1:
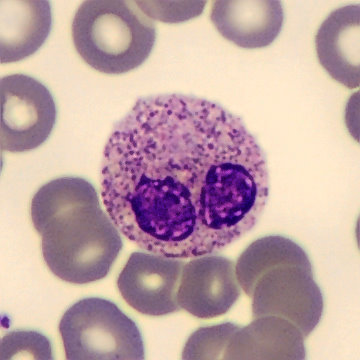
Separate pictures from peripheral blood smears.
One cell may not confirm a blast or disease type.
Neutrophil.
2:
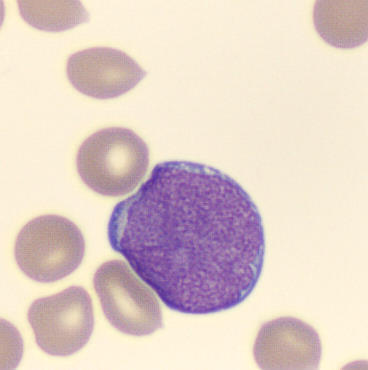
Undifferentiated blast.
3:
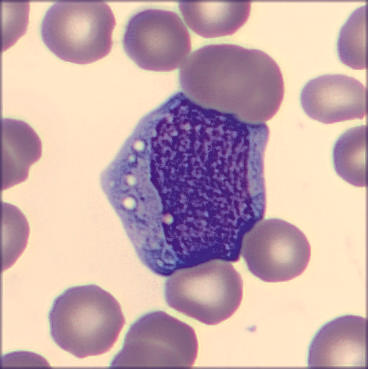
Lymphoblast.
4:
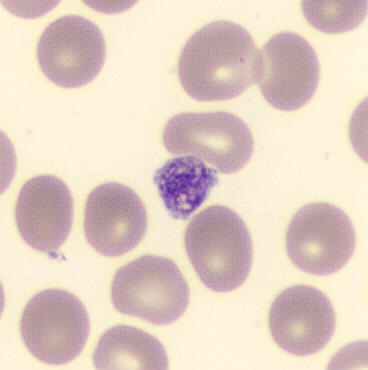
Giant platelet.